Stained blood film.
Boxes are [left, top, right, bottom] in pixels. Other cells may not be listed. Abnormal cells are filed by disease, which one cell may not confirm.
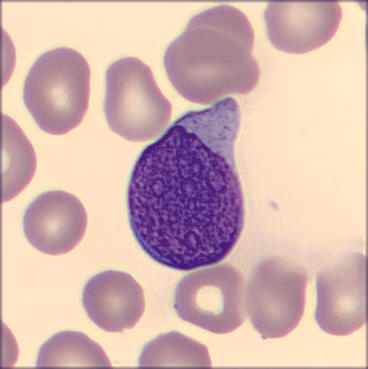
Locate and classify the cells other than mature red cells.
Myeloblast: [124, 102, 247, 272]